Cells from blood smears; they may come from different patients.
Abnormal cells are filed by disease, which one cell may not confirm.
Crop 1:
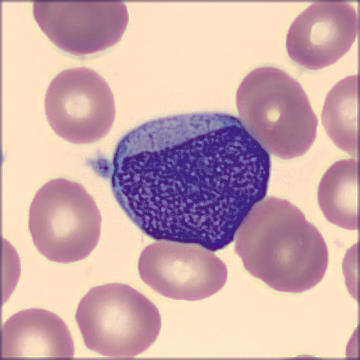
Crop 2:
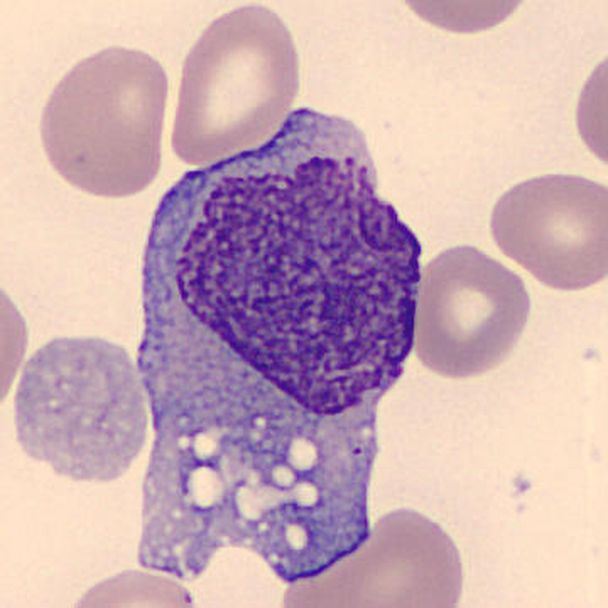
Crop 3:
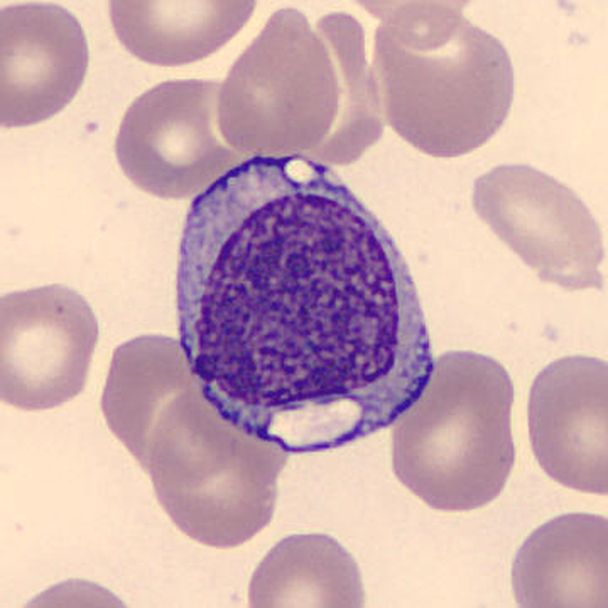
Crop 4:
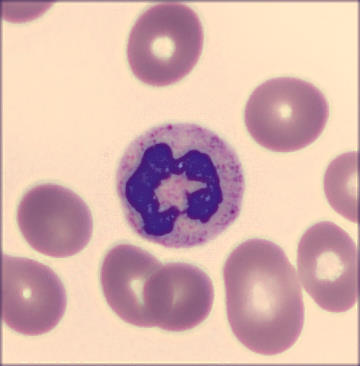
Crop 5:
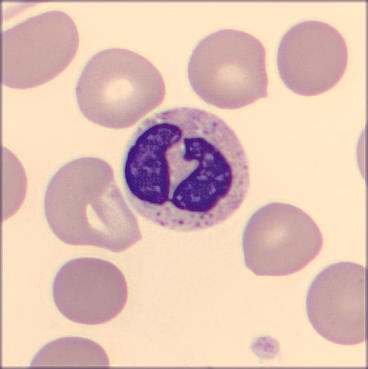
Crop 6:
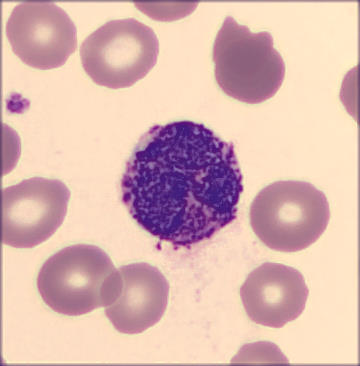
Crop 1: myeloblast
Crop 2: monoblast
Crop 3: monoblast
Crop 4: neutrophil
Crop 5: neutrophil
Crop 6: basophil